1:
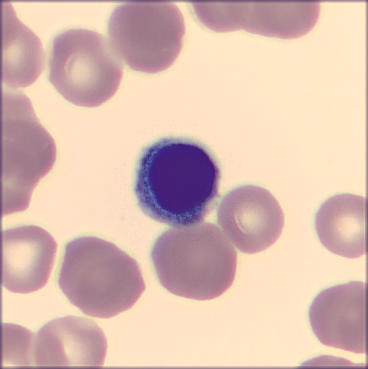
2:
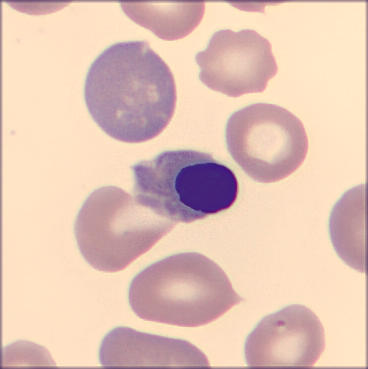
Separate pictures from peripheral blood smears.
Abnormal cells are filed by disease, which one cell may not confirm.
1: erythroblast
2: erythroblast